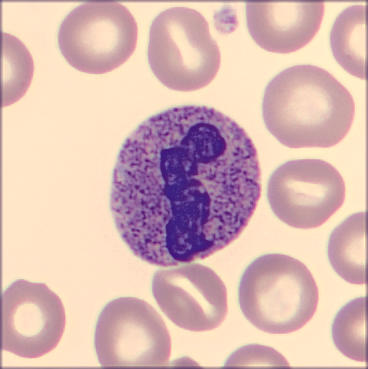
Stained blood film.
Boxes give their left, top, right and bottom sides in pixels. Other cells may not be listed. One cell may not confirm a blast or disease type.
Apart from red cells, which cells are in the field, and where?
Neutrophil: left=107, top=103, right=262, bottom=268